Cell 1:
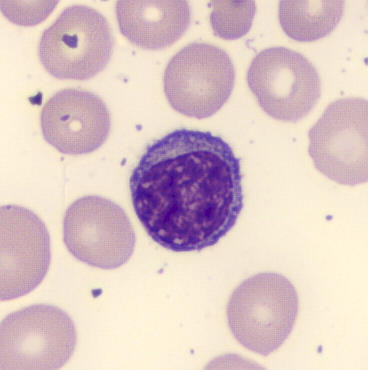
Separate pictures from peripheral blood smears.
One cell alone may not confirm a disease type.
Lymphoblast.
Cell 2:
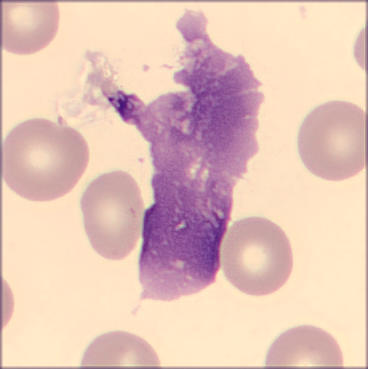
Lysed cell.
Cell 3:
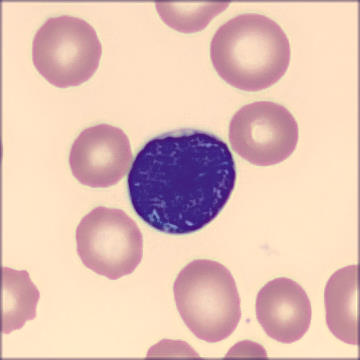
Undifferentiated blast.
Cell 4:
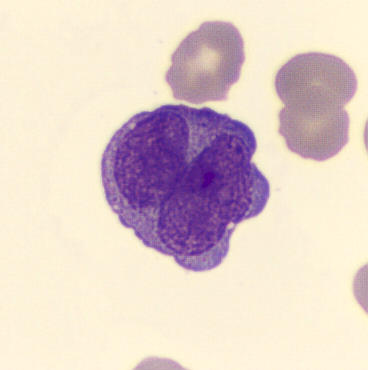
Acute promyelocytic leukemia (AML-M3) cell.